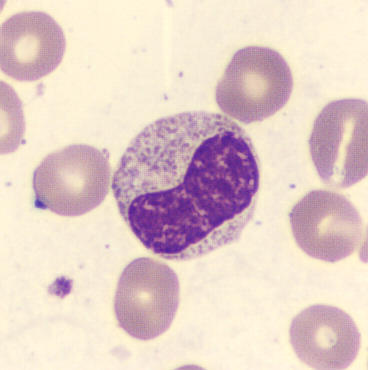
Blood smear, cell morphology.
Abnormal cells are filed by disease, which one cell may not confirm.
Metamyelocyte.